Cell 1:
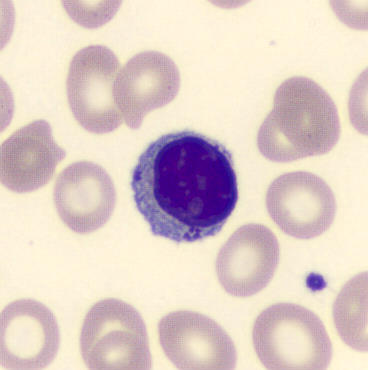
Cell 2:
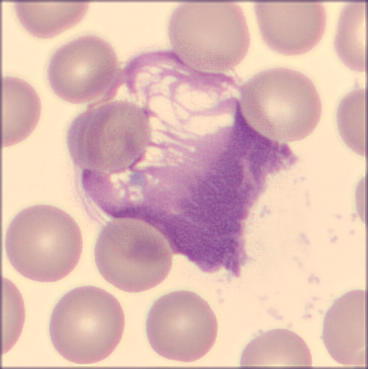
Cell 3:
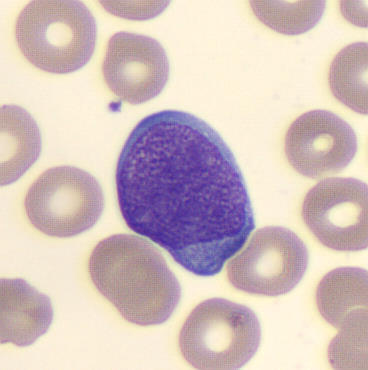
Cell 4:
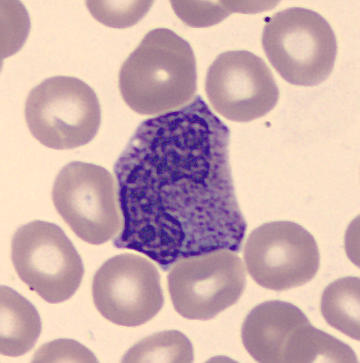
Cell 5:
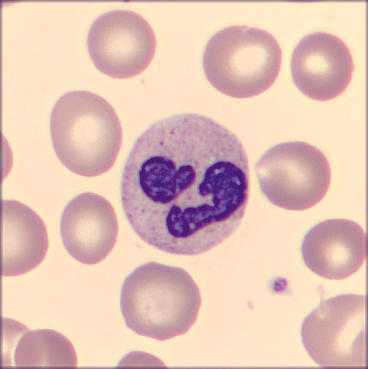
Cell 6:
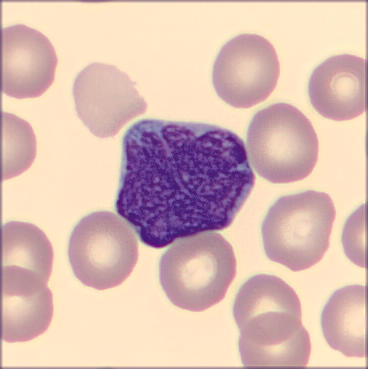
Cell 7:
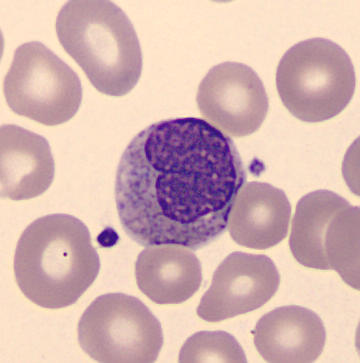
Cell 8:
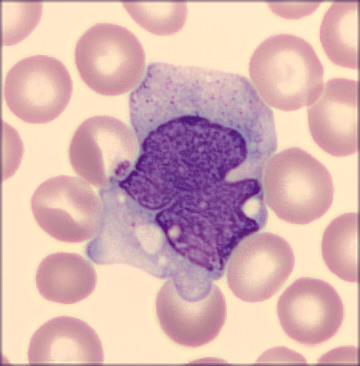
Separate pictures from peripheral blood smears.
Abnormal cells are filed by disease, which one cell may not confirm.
Cell 1: lymphocyte
Cell 2: lysed cell
Cell 3: myeloblast
Cell 4: metamyelocyte
Cell 5: neutrophil
Cell 6: lymphoblast
Cell 7: metamyelocyte
Cell 8: monocyte